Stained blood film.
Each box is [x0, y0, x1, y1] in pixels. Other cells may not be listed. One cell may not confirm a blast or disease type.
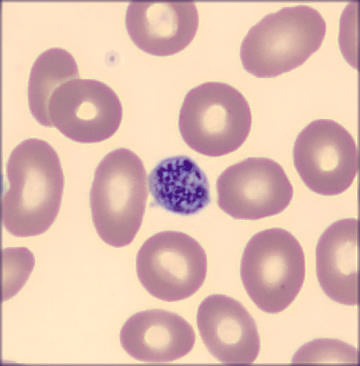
[143, 139, 214, 219]: giant platelet